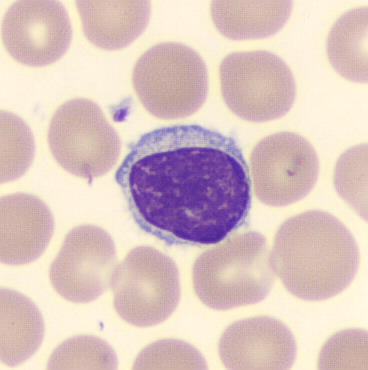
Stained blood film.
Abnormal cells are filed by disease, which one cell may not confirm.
The cell is a marginal zone lymphoma cell.